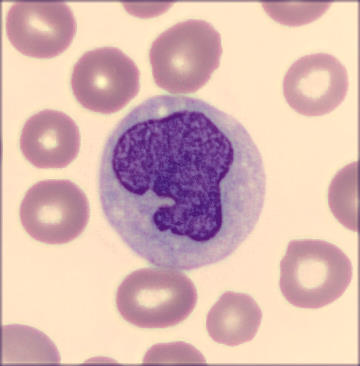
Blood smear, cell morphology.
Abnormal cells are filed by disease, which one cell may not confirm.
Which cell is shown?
The cell is a monocyte.